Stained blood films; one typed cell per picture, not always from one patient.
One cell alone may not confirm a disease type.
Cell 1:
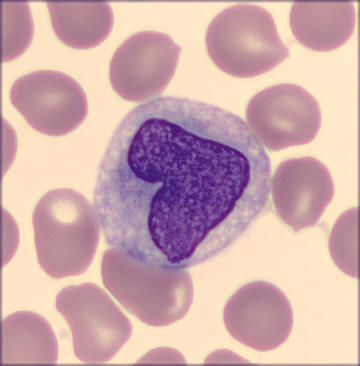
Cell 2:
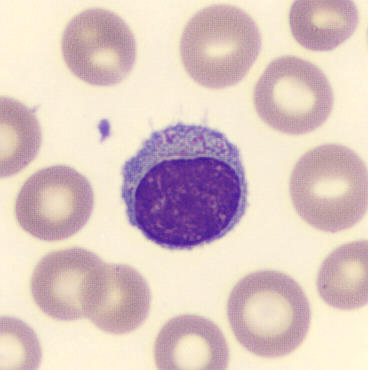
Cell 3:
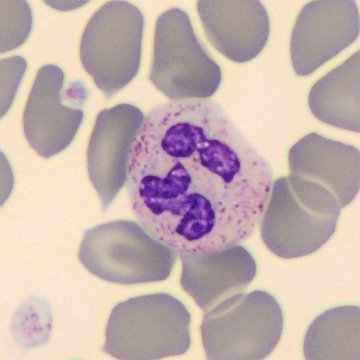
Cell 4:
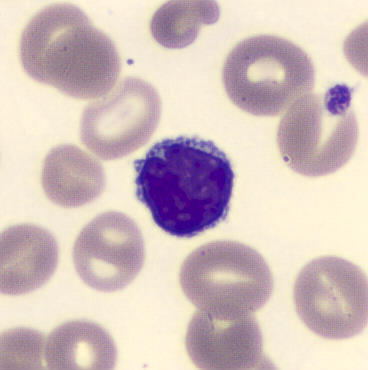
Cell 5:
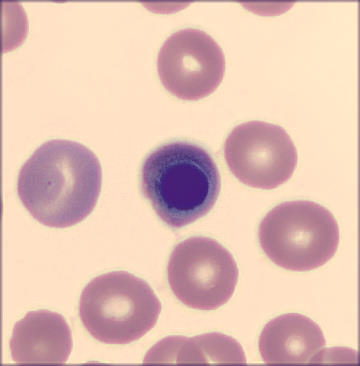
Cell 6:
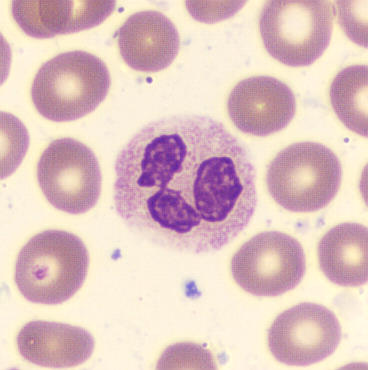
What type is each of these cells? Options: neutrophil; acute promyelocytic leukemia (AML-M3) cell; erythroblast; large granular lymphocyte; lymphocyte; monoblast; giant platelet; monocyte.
Cell 1: monocyte
Cell 2: large granular lymphocyte
Cell 3: neutrophil
Cell 4: lymphocyte
Cell 5: erythroblast
Cell 6: neutrophil